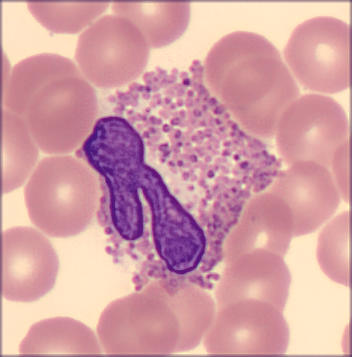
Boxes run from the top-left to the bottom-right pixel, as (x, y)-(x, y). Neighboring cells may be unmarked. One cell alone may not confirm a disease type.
Blood smear, cell morphology.
Eosinophil: (83, 62)-(274, 297)